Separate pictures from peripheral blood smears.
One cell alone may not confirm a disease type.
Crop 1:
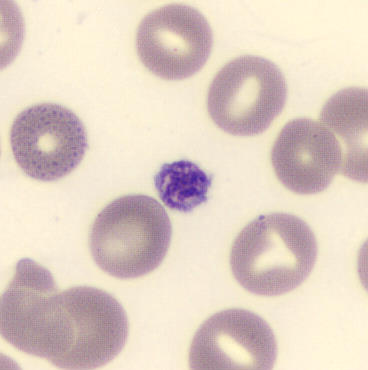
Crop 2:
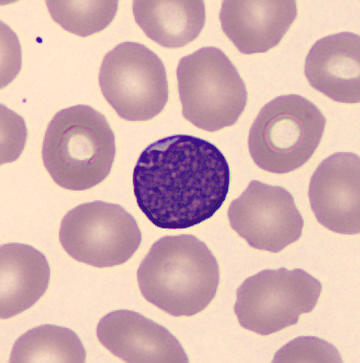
Crop 1: giant platelet
Crop 2: follicular lymphoma cell